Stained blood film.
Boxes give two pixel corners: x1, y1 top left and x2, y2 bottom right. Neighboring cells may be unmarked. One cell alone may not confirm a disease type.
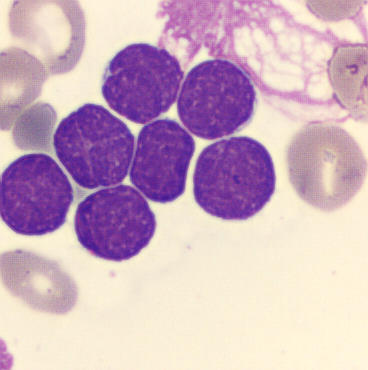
5 cells are marked: follicular lymphoma cell (5).
x1=51 y1=85 x2=136 y2=187: follicular lymphoma cell
x1=54 y1=187 x2=163 y2=250: follicular lymphoma cell
x1=85 y1=27 x2=167 y2=114: follicular lymphoma cell
x1=170 y1=46 x2=260 y2=140: follicular lymphoma cell
x1=189 y1=131 x2=274 y2=204: follicular lymphoma cell